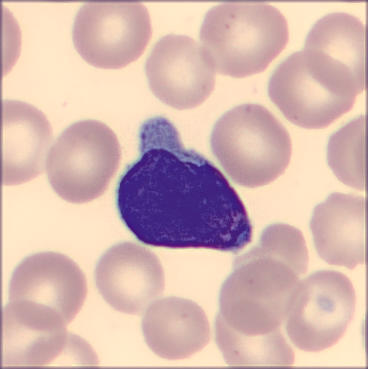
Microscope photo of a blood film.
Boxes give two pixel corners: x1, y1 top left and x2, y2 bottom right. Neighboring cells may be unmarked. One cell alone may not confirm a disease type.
Sézary cell: x1=112 y1=118 x2=251 y2=253